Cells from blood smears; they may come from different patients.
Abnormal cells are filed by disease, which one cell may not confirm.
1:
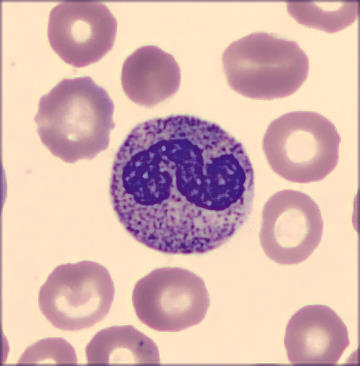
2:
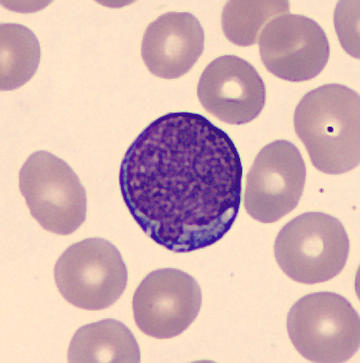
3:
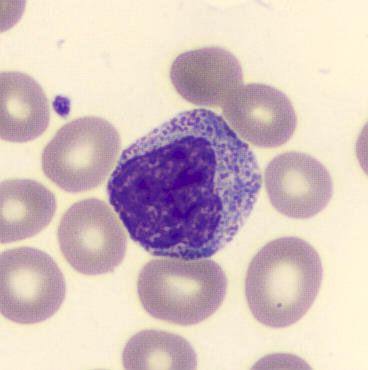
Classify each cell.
1: neutrophil
2: lymphoblast
3: myelocyte